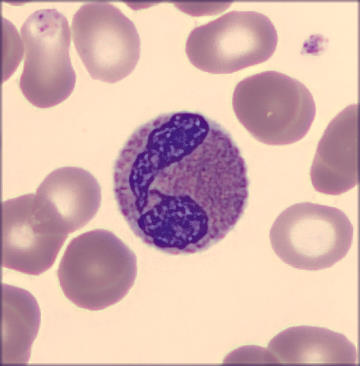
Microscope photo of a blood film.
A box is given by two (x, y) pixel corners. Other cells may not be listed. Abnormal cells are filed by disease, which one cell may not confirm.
(110, 107)-(250, 255): eosinophil